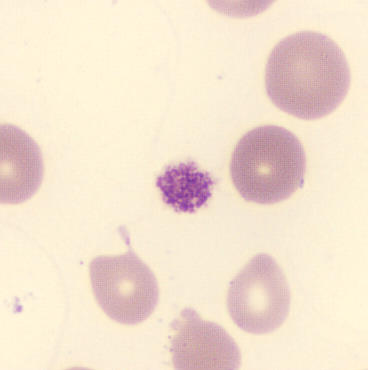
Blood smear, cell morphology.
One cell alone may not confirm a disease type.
Classified as a giant platelet.